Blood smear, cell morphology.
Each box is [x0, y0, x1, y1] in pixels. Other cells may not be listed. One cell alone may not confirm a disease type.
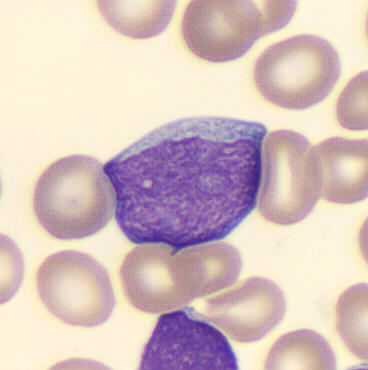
[99, 107, 270, 253]: lymphoblast